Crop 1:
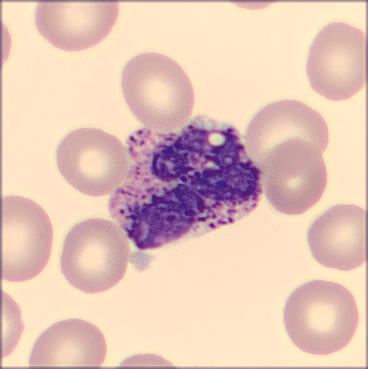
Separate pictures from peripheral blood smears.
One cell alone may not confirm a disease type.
Basophil.
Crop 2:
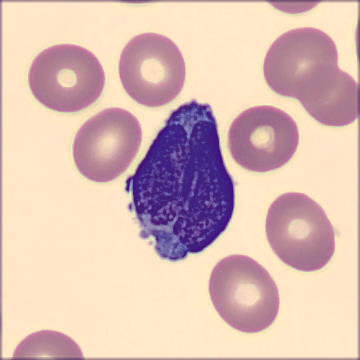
Acute promyelocytic leukemia (AML-M3) cell.
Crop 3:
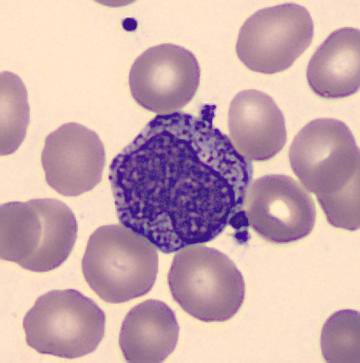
Myelocyte.